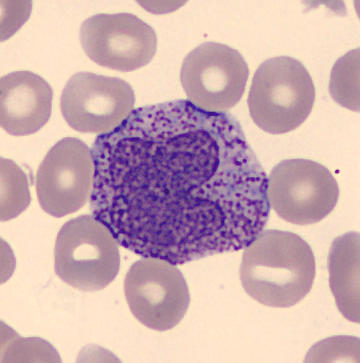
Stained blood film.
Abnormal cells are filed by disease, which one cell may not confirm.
Myelocyte.